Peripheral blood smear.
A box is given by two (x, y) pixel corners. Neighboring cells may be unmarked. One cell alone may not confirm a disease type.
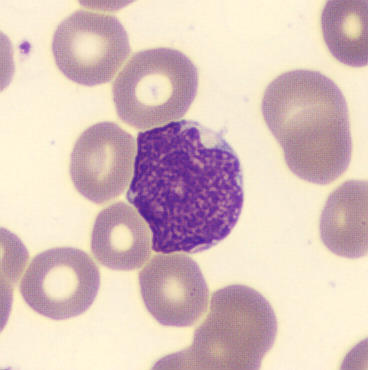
Undifferentiated blast or myeloblast (labeled differently on repeated readings): (125, 116)-(248, 258)